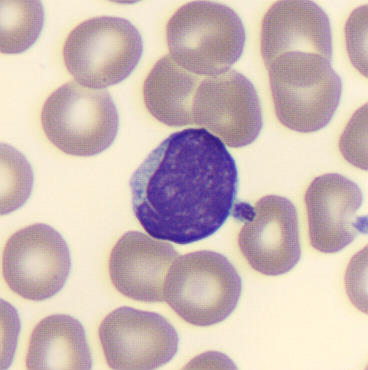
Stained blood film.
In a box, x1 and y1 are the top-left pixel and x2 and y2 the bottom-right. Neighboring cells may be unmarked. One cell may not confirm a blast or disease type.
Follicular lymphoma cell: x1=128 y1=125 x2=241 y2=246